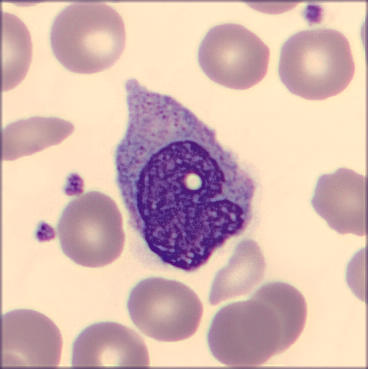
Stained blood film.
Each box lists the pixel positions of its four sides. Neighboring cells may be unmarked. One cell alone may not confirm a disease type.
left=111, top=85, right=255, bottom=274: monocyte